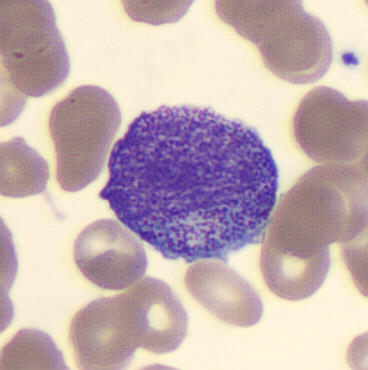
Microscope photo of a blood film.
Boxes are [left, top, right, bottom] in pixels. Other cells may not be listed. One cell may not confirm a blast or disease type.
Promyelocyte: [101, 99, 281, 265]